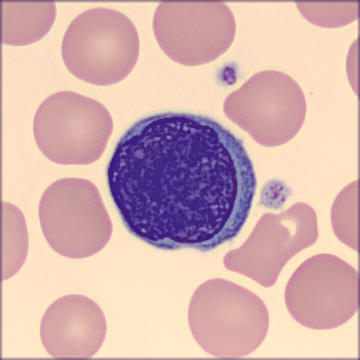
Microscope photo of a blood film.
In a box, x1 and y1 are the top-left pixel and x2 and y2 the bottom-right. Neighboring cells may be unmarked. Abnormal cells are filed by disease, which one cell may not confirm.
Sézary cell: x1=105 y1=110 x2=257 y2=254